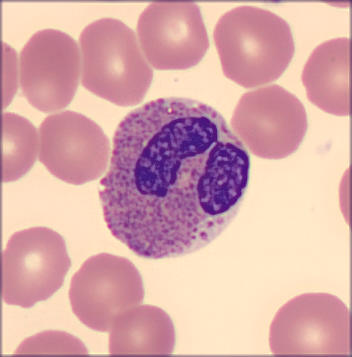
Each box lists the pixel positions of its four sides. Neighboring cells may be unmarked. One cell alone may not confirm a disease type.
Blood smear, cell morphology.
Eosinophil: left=97, top=94, right=250, bottom=260